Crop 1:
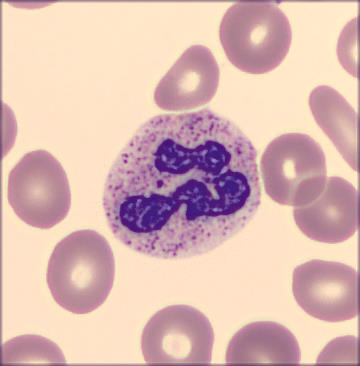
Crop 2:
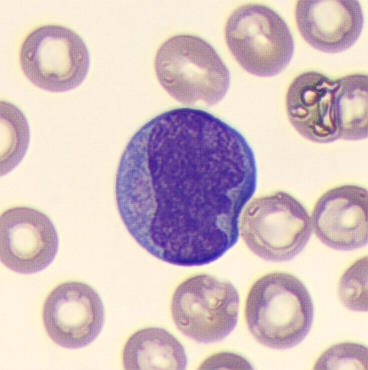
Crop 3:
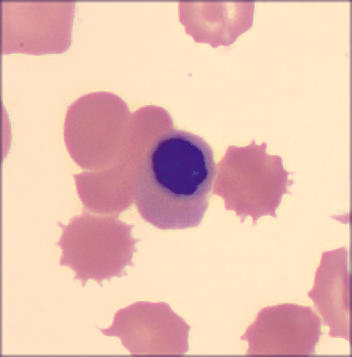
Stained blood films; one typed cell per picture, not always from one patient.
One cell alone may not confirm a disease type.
Crop 1: neutrophil
Crop 2: acute promyelocytic leukemia (AML-M3) cell
Crop 3: erythroblast